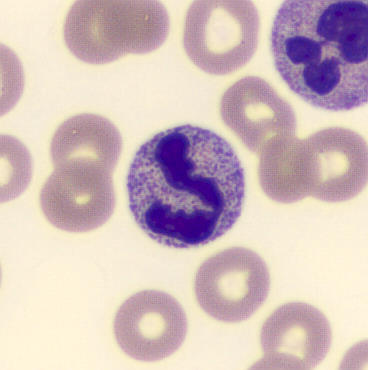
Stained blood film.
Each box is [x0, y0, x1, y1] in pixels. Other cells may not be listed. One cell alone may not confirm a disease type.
[124, 120, 250, 253]: neutrophil
[268, 0, 368, 113]: neutrophil